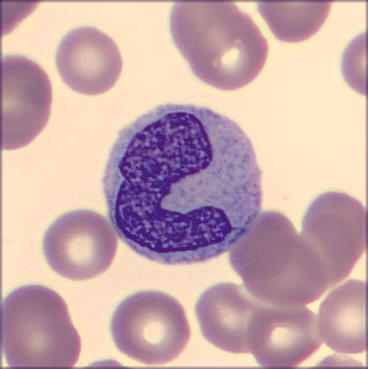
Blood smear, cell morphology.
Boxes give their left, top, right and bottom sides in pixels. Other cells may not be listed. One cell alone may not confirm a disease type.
Monocyte: left=99, top=101, right=262, bottom=268